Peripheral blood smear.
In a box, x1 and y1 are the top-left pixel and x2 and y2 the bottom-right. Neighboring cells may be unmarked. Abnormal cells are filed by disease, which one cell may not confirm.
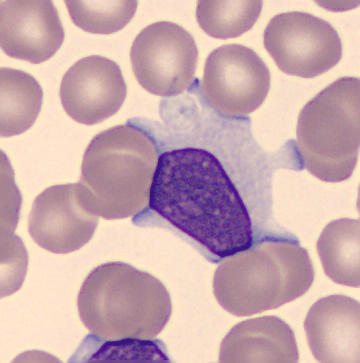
Large granular lymphocyte: x1=114 y1=49 x2=240 y2=217